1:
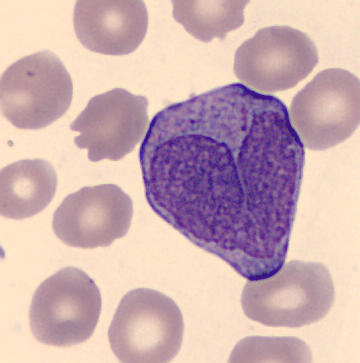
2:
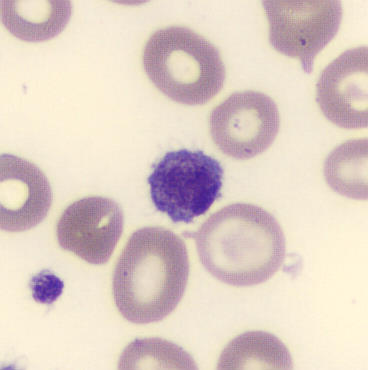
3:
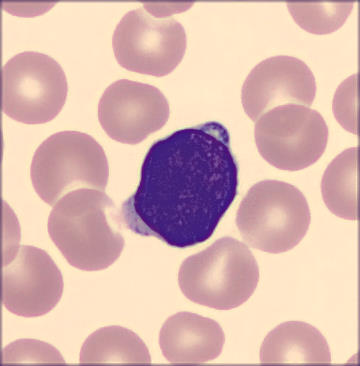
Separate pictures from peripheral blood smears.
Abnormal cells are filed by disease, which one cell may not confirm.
1: acute promyelocytic leukemia (AML-M3) cell
2: giant platelet
3: Sézary cell